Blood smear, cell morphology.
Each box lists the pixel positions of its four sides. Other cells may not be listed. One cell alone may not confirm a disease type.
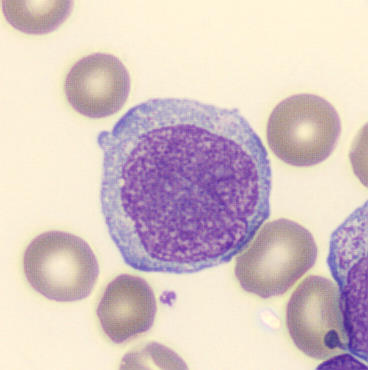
Monoblast: left=95, top=94, right=276, bottom=276